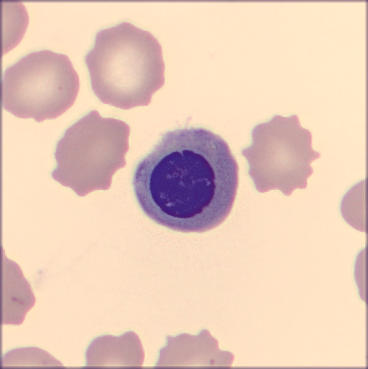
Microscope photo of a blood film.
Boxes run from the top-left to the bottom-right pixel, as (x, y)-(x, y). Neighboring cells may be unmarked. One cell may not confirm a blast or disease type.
Erythroblast: (133, 124)-(239, 234)